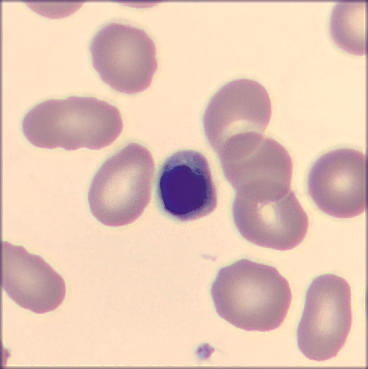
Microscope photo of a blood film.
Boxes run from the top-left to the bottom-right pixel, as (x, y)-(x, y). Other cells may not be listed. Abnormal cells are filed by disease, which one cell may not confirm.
(153, 149)-(221, 221): erythroblast